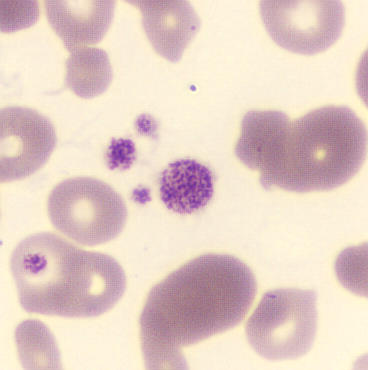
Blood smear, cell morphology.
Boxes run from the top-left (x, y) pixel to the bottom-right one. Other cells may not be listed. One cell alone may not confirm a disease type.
(146, 157) to (240, 212): giant platelet